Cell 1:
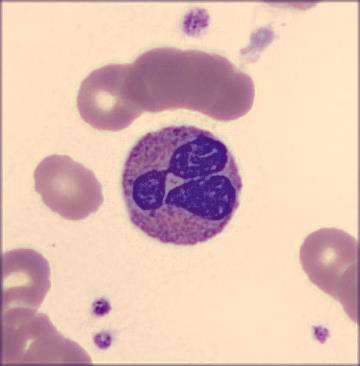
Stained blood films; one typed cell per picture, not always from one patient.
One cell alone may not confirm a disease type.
Eosinophil.
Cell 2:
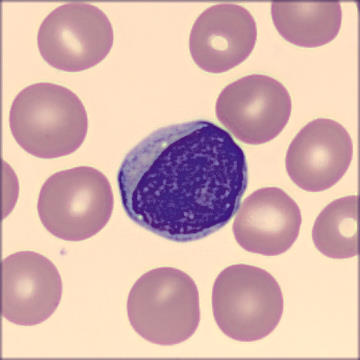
Chronic lymphocytic leukemia cell.
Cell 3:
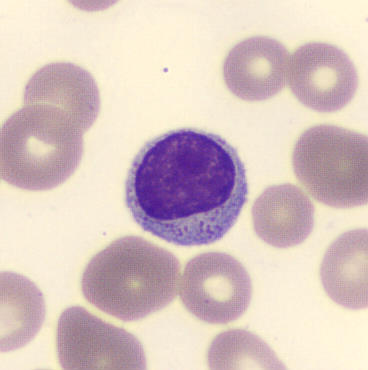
Large granular lymphocyte.
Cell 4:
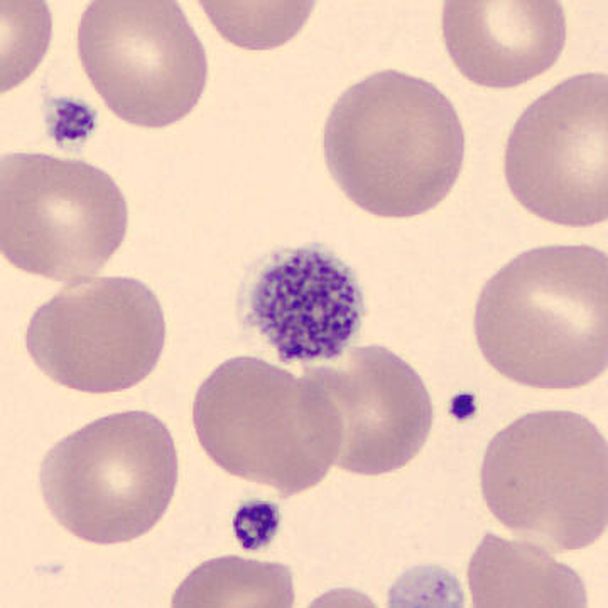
Giant platelet.
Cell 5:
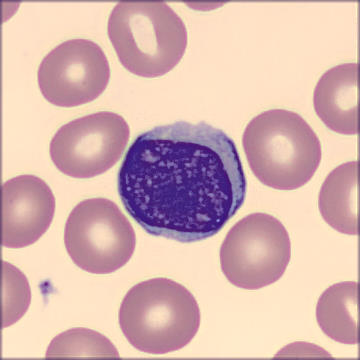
Chronic lymphocytic leukemia cell.
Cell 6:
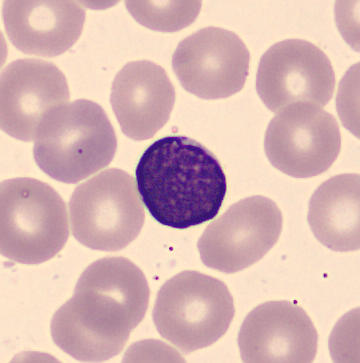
Follicular lymphoma cell.